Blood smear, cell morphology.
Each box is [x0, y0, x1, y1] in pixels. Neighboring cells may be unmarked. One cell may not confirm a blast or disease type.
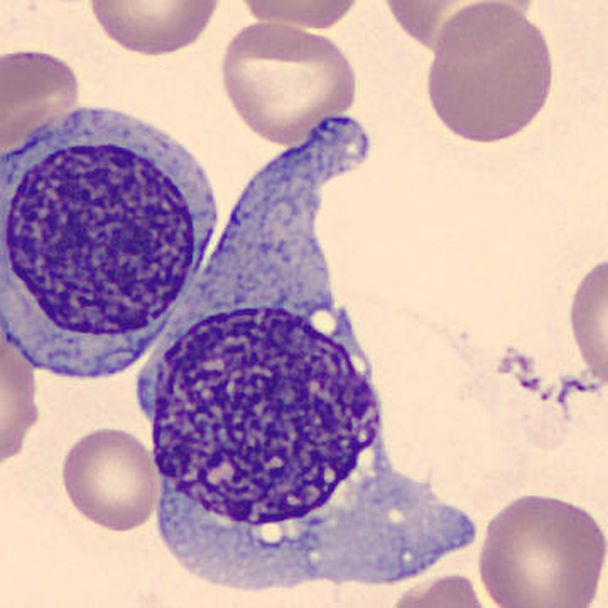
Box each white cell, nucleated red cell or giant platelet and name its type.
Monoblast: [0, 104, 219, 380]
Monoblast: [137, 111, 400, 593]